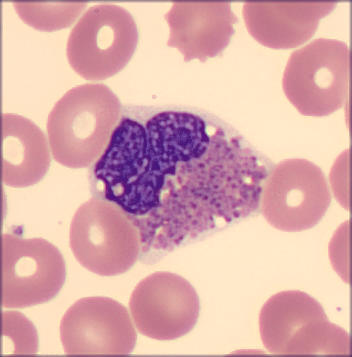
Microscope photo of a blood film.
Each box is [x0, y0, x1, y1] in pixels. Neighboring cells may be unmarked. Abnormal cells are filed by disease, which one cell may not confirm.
[89, 100, 268, 266]: eosinophil